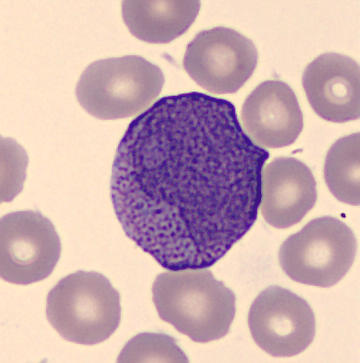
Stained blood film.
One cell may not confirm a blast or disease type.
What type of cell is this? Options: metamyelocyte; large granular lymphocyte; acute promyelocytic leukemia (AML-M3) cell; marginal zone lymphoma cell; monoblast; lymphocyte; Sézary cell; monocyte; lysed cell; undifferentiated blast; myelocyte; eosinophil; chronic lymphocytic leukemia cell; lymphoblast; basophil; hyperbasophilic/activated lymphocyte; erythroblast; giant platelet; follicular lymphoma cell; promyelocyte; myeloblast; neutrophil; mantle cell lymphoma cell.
Acute promyelocytic leukemia (AML-M3) cell.